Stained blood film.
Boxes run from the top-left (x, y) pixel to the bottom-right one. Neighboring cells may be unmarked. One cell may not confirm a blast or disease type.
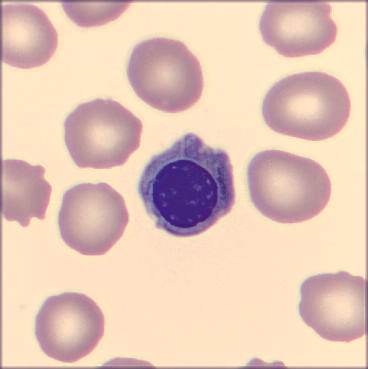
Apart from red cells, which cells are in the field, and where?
Erythroblast: (137, 131) to (235, 238)